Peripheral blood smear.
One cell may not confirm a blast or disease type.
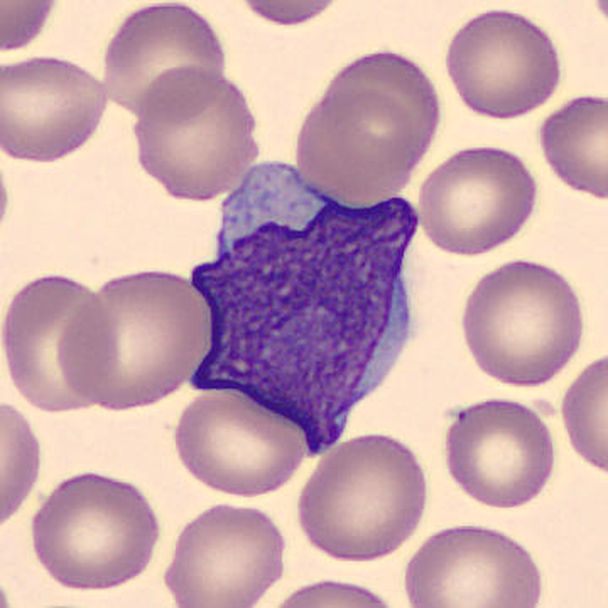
Myeloblast.